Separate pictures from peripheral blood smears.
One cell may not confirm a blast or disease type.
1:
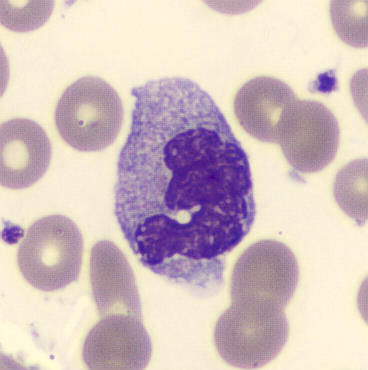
Monocyte.
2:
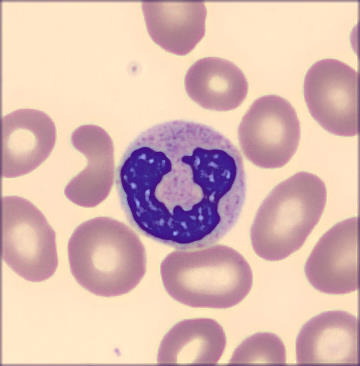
Neutrophil.
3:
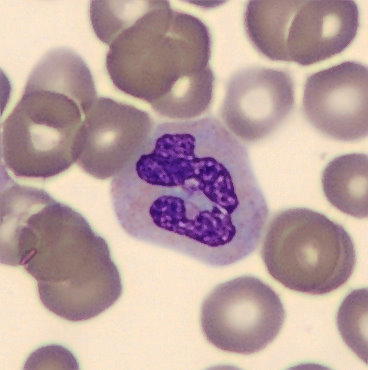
Neutrophil.
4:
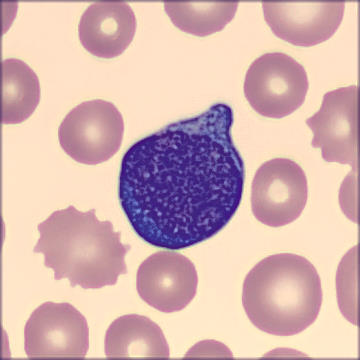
Lymphoblast.